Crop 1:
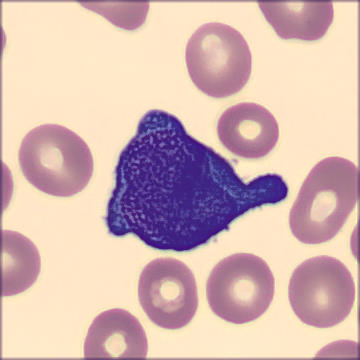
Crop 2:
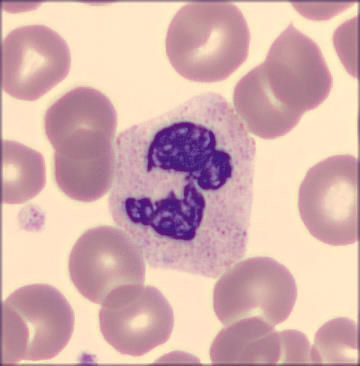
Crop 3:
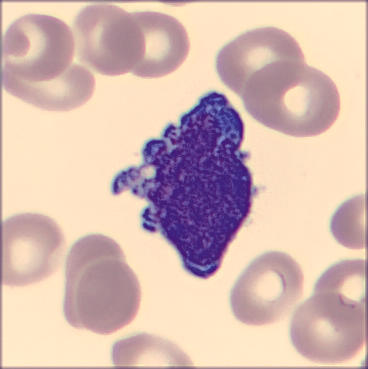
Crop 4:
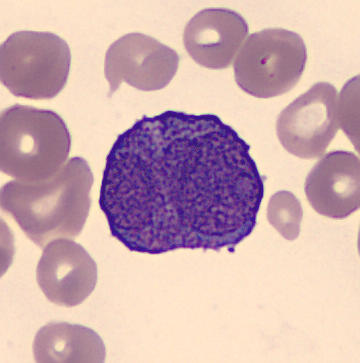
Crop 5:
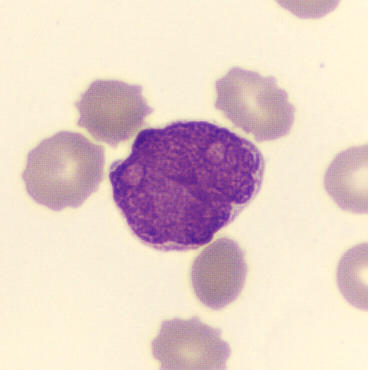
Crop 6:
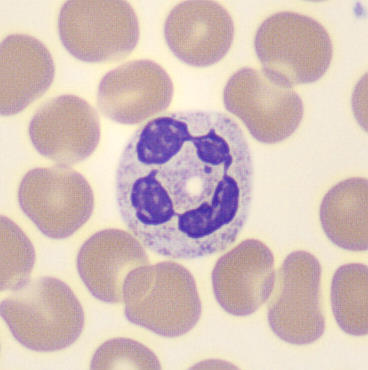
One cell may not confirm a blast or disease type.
Separate pictures from peripheral blood smears.
Crop 1: acute promyelocytic leukemia (AML-M3) cell
Crop 2: neutrophil
Crop 3: acute promyelocytic leukemia (AML-M3) cell
Crop 4: acute promyelocytic leukemia (AML-M3) cell
Crop 5: acute promyelocytic leukemia (AML-M3) cell
Crop 6: neutrophil